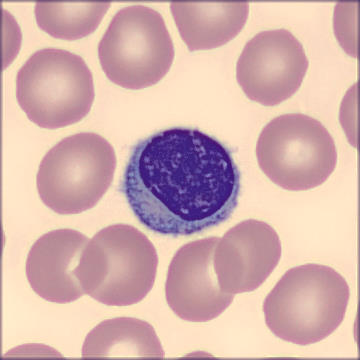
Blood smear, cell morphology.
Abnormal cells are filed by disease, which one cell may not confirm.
The cell is a large granular lymphocyte.